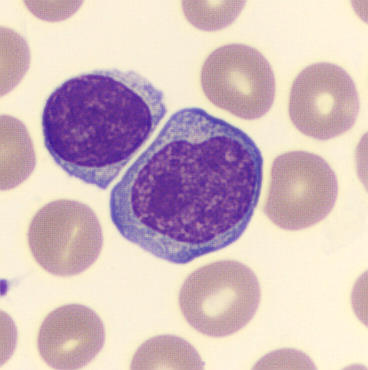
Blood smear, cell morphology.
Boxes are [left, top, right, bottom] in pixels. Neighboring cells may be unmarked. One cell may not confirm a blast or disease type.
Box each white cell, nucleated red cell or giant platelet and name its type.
Lymphocyte: [38, 64, 164, 188]
Hyperbasophilic/activated lymphocyte: [109, 107, 266, 266]